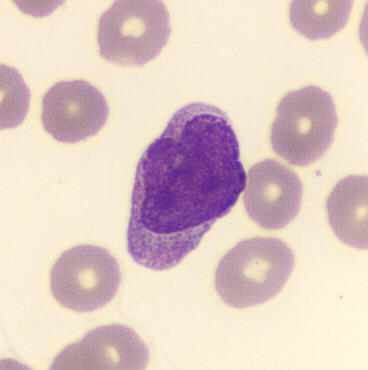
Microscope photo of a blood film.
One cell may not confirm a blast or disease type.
Acute promyelocytic leukemia (AML-M3) cell.